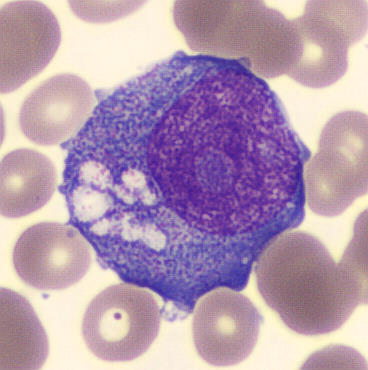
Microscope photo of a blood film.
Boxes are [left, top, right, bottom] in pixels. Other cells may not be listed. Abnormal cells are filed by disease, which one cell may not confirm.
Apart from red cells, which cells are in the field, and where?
Monoblast: [62, 47, 308, 319]